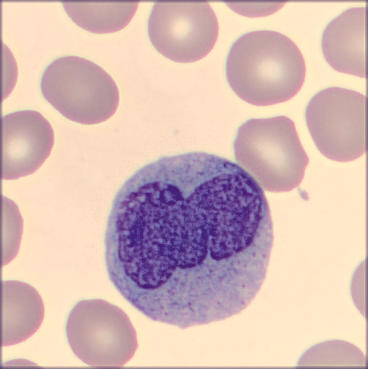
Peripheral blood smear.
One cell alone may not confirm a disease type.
Monocyte.